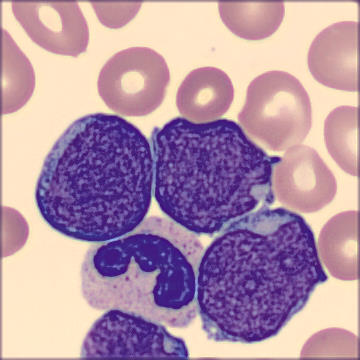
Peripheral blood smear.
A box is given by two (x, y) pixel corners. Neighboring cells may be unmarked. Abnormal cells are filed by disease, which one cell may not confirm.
3 cells are marked: undifferentiated blast (3).
Undifferentiated blast: (33, 112)-(154, 242)
Undifferentiated blast: (148, 115)-(272, 239)
Undifferentiated blast: (196, 209)-(324, 344)